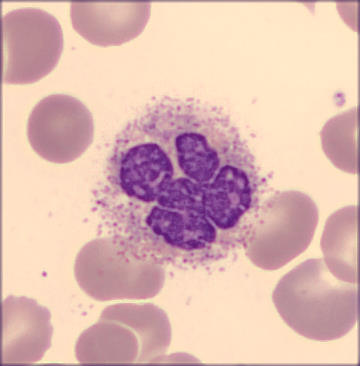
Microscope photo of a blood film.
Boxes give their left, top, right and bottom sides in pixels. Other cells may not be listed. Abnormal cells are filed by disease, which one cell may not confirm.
left=95, top=92, right=261, bottom=275: lysed cell